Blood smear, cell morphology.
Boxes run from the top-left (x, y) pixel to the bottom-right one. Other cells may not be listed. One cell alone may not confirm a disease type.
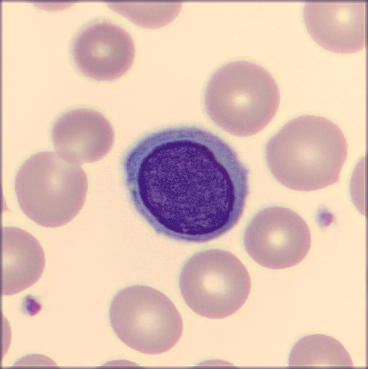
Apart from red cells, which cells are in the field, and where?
Lymphocyte: (121, 123) to (250, 244)